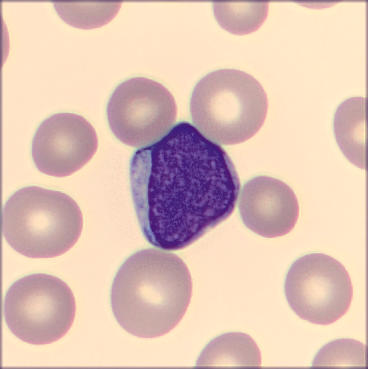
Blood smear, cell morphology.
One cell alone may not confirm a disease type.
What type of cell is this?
The cell is a chronic lymphocytic leukemia cell.